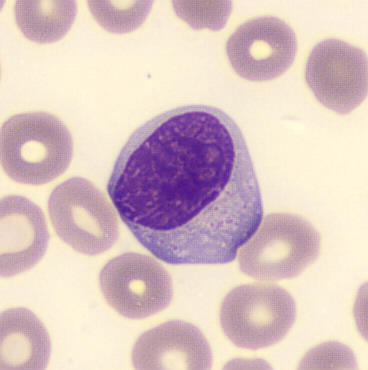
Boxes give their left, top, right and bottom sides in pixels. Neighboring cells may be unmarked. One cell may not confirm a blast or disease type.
Microscope photo of a blood film.
Hyperbasophilic/activated lymphocyte: left=106, top=101, right=265, bottom=266